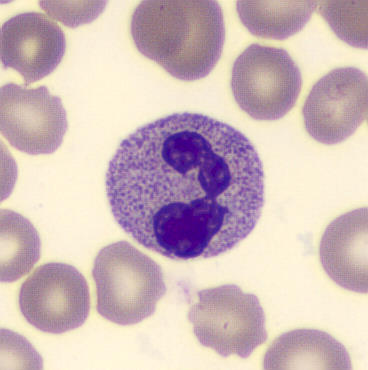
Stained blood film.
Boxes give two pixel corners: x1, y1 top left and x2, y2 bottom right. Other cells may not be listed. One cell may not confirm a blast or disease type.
Neutrophil: x1=103 y1=106 x2=269 y2=260